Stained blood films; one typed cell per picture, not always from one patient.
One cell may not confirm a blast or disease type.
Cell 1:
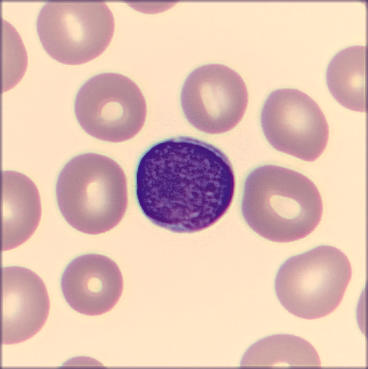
Lymphoblast.
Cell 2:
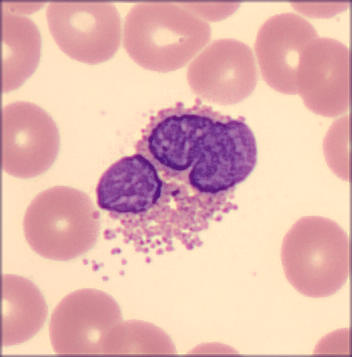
Eosinophil.
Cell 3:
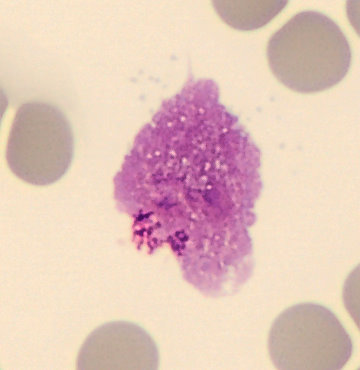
Lysed cell.
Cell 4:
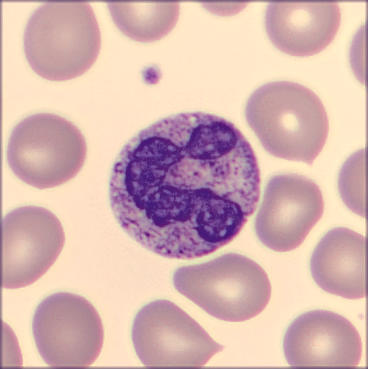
Neutrophil.